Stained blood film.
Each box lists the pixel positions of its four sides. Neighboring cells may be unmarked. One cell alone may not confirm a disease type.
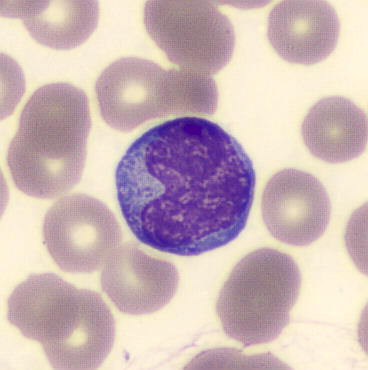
Hyperbasophilic/activated lymphocyte: left=112, top=116, right=259, bottom=260